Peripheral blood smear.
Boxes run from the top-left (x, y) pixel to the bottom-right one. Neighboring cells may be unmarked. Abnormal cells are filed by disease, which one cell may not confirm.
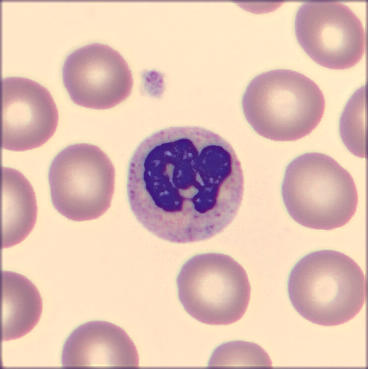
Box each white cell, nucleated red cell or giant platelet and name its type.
Neutrophil: (126, 123) to (244, 243)